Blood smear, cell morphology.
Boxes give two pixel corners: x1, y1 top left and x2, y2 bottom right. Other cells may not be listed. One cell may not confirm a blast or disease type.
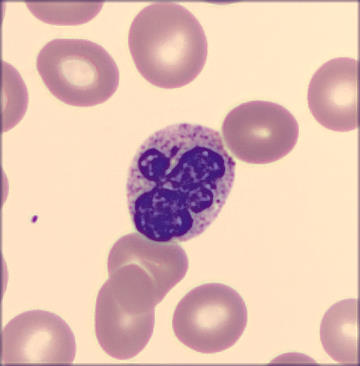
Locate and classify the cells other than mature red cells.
Neutrophil: x1=125 y1=120 x2=236 y2=244